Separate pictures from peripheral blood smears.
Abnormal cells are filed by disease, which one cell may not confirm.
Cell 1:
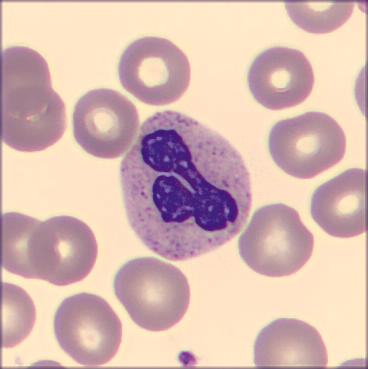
Neutrophil.
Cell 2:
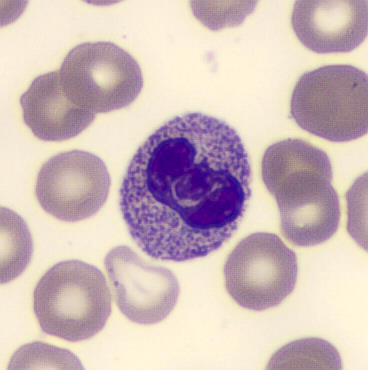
Neutrophil.
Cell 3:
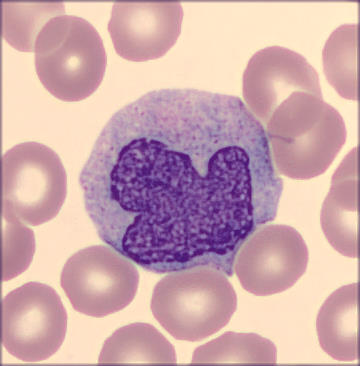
Monocyte.
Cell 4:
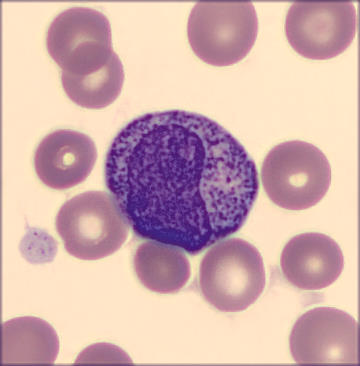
Metamyelocyte.